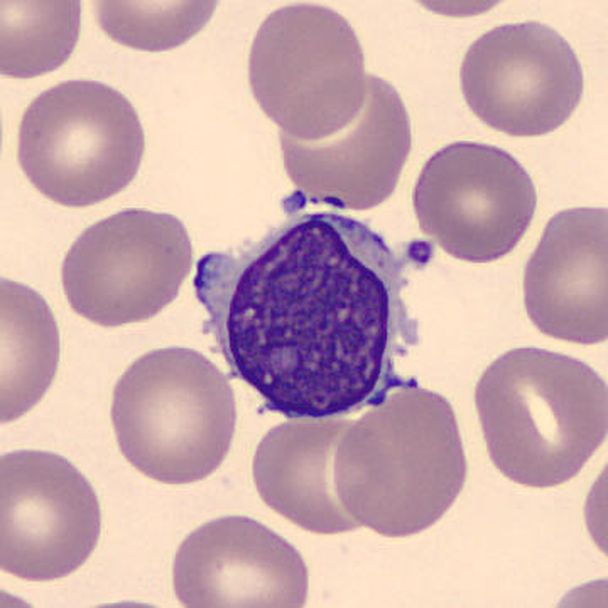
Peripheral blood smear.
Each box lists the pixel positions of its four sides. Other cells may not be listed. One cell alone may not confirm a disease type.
Marginal zone lymphoma cell: left=197, top=202, right=413, bottom=421